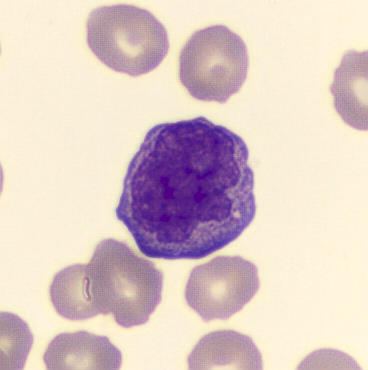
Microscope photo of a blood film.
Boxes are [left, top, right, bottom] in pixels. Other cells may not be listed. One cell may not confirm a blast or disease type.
[114, 115, 261, 263]: acute promyelocytic leukemia (AML-M3) cell